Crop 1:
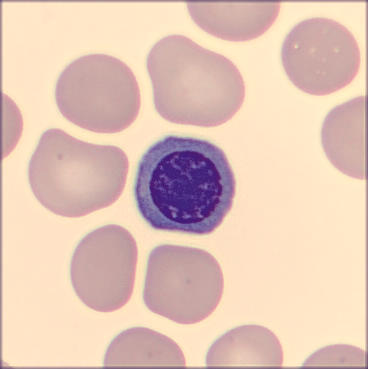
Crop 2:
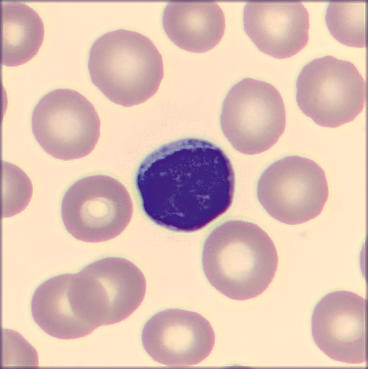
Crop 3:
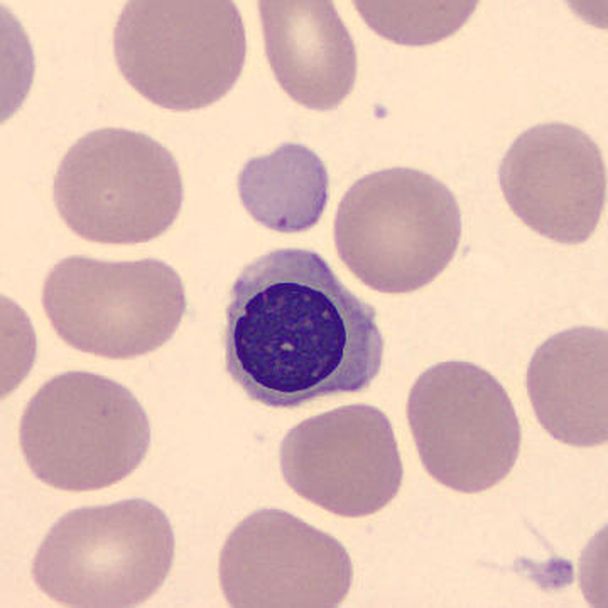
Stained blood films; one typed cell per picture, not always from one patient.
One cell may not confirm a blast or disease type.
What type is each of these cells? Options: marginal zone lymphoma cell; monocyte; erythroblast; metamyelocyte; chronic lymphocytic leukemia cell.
Crop 1: erythroblast
Crop 2: chronic lymphocytic leukemia cell
Crop 3: erythroblast